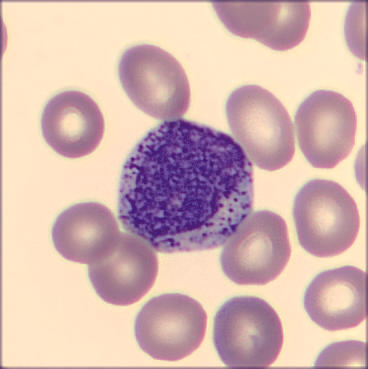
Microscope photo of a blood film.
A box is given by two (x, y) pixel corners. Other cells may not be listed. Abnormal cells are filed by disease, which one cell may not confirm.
Myelocyte: (114, 118)-(255, 254)